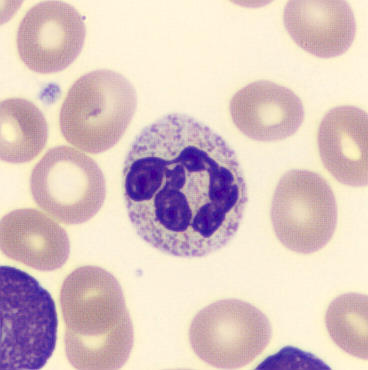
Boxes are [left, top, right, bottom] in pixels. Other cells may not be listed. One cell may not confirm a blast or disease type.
Blood smear, cell morphology.
Neutrophil: [122, 109, 251, 260]